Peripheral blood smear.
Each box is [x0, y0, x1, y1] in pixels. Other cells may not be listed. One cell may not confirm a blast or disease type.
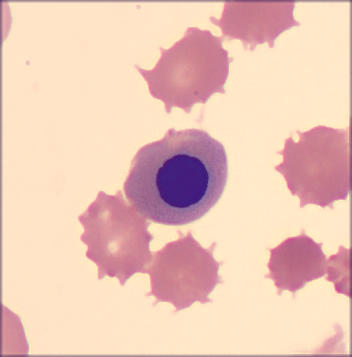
Erythroblast: [125, 128, 229, 227]